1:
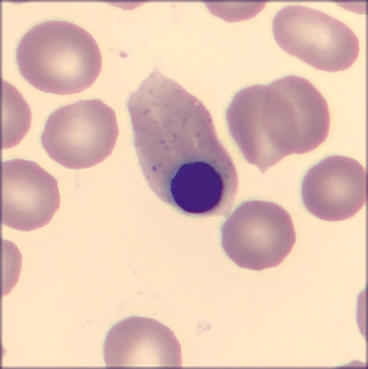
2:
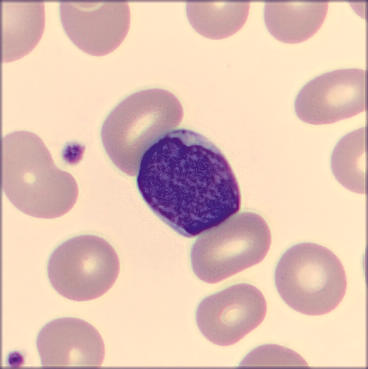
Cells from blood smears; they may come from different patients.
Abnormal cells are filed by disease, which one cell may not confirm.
1: erythroblast
2: chronic lymphocytic leukemia cell